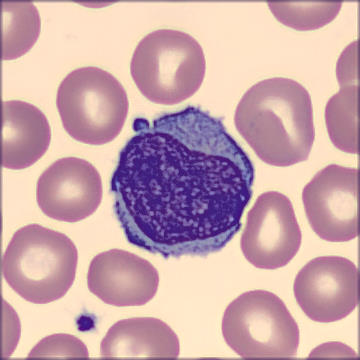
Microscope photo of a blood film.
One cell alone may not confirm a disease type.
The cell is a chronic lymphocytic leukemia cell.